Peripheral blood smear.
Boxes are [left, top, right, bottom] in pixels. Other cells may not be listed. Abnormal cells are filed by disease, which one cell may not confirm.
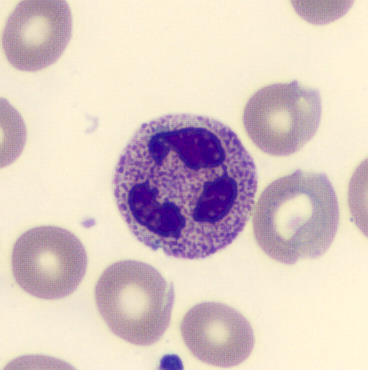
Neutrophil: [111, 107, 259, 260]